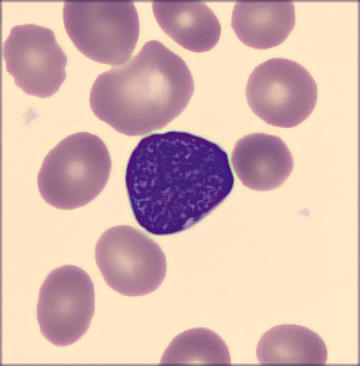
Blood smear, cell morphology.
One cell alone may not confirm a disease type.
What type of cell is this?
This is a follicular lymphoma cell.